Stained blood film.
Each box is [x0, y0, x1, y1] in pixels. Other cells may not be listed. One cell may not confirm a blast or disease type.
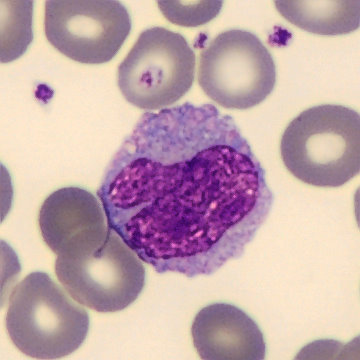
Monocyte: [95, 100, 275, 279]